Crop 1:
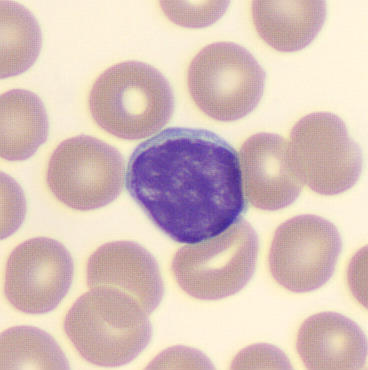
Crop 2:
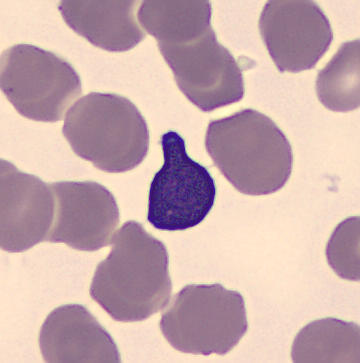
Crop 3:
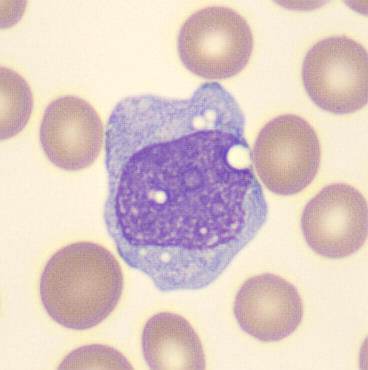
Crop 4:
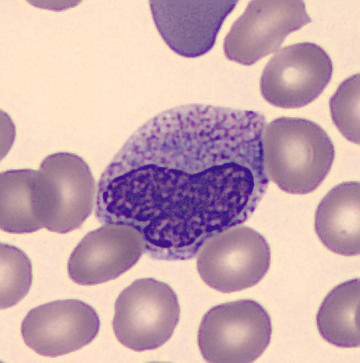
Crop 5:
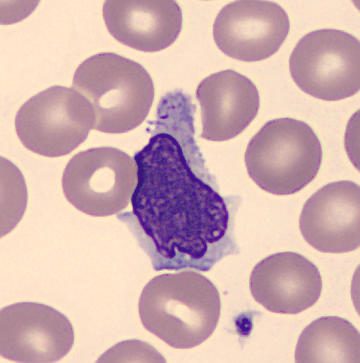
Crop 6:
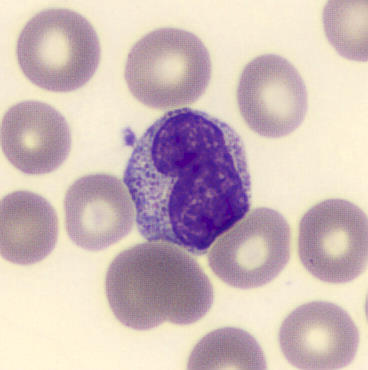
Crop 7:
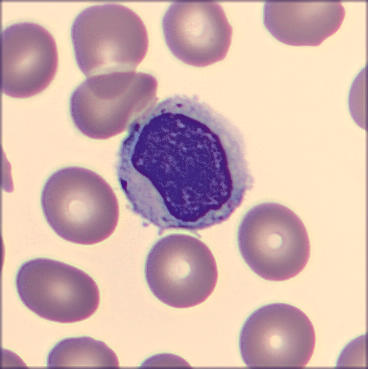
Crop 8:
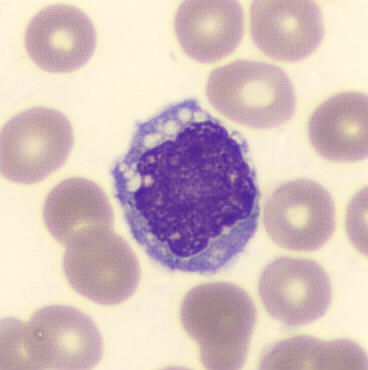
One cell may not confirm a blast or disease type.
Stained blood films; one typed cell per picture, not always from one patient.
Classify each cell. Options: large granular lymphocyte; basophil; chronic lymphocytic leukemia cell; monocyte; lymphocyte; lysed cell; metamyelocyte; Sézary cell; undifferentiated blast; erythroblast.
Crop 1: chronic lymphocytic leukemia cell
Crop 2: Sézary cell
Crop 3: monocyte
Crop 4: metamyelocyte
Crop 5: large granular lymphocyte
Crop 6: metamyelocyte
Crop 7: large granular lymphocyte
Crop 8: monocyte